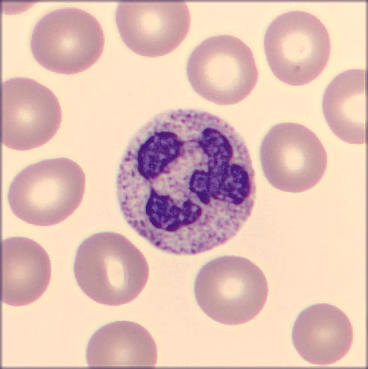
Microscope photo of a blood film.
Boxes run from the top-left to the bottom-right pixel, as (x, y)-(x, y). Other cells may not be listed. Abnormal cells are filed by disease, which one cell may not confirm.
Neutrophil: (114, 104)-(256, 257)